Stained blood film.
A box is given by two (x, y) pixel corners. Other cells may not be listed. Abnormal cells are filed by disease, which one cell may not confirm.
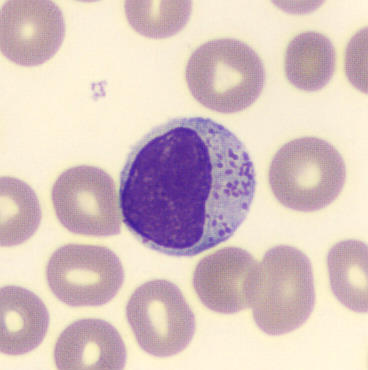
Large granular lymphocyte: (115, 115)-(259, 261)